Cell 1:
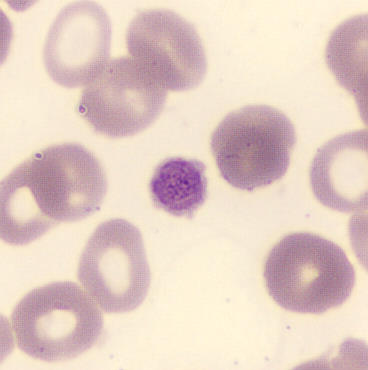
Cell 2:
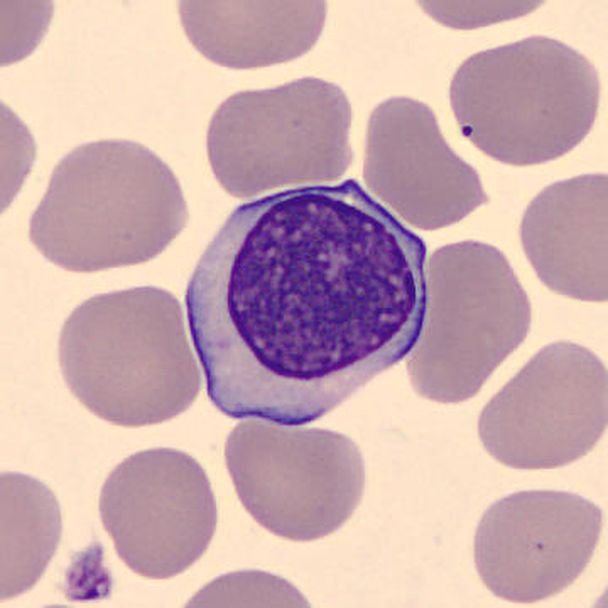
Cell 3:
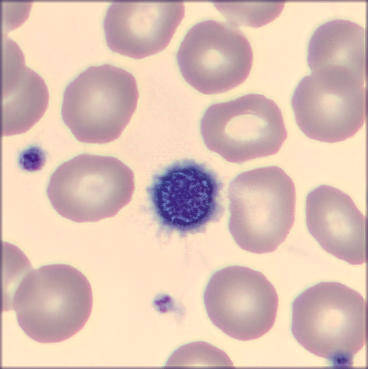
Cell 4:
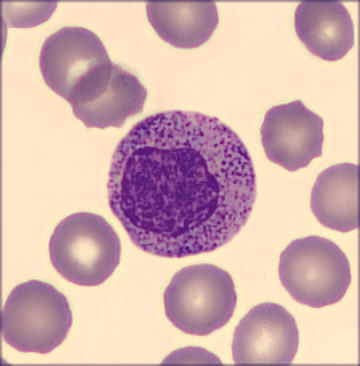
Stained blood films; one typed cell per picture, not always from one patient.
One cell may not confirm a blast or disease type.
Cell 1: giant platelet
Cell 2: marginal zone lymphoma cell
Cell 3: giant platelet
Cell 4: myelocyte